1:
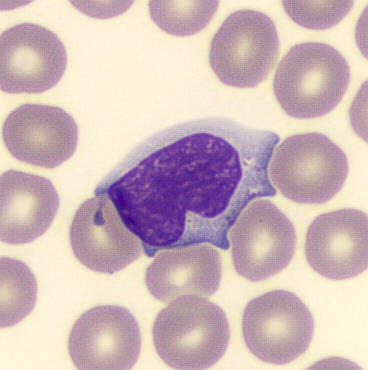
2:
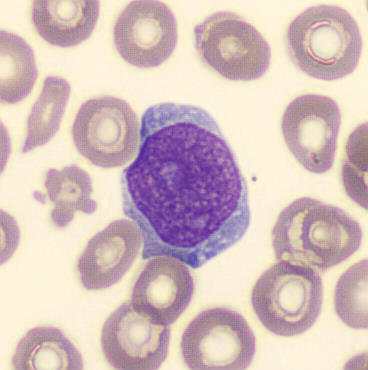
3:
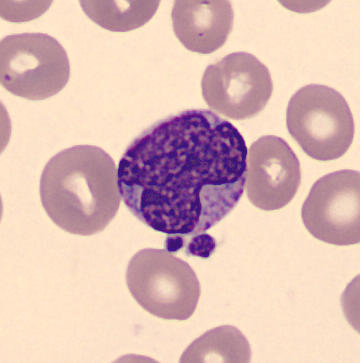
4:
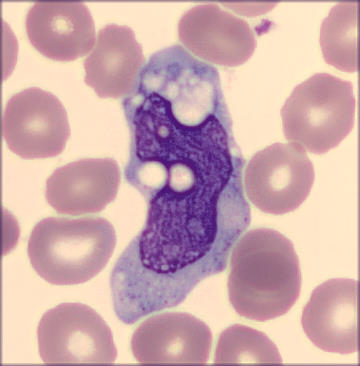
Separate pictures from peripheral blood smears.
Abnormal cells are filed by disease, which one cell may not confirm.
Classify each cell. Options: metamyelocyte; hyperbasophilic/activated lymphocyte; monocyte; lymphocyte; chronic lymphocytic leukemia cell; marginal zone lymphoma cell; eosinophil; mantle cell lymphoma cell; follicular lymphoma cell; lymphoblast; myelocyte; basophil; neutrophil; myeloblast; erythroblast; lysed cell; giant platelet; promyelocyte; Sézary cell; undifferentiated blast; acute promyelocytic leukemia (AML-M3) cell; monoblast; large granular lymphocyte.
1: hyperbasophilic/activated lymphocyte
2: undifferentiated blast
3: metamyelocyte
4: monocyte